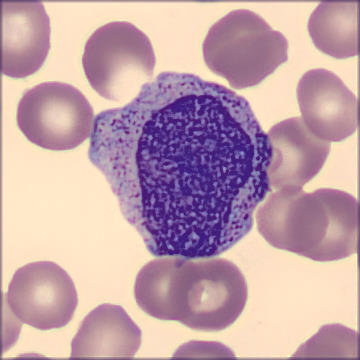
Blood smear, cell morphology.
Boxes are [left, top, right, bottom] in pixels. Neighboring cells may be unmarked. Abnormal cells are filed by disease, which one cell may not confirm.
Acute promyelocytic leukemia (AML-M3) cell: [87, 69, 270, 260]